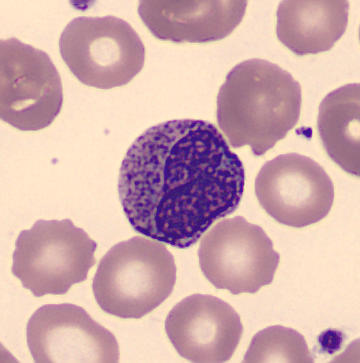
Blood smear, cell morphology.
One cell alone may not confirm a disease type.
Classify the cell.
The cell is a metamyelocyte.